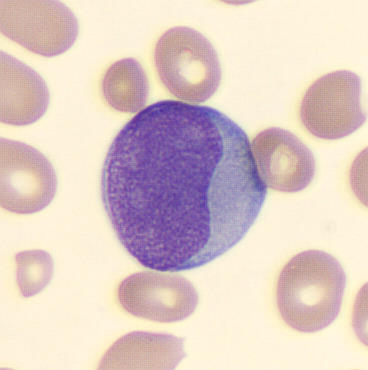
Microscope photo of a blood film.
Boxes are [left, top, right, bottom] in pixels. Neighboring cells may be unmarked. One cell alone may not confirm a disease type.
[96, 99, 268, 276]: myeloblast